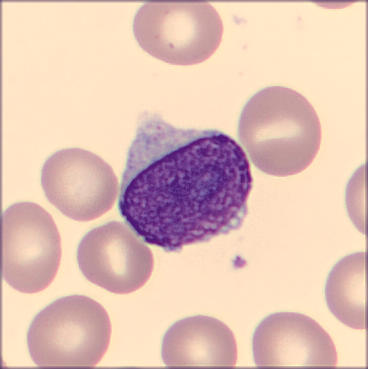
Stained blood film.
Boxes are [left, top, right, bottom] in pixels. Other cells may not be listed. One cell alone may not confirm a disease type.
Lymphoblast: [117, 119, 254, 251]